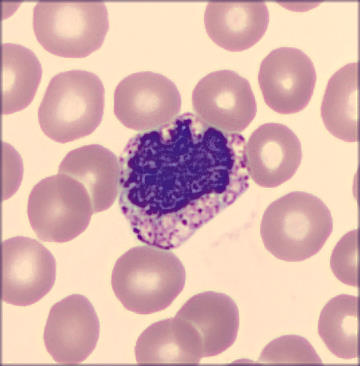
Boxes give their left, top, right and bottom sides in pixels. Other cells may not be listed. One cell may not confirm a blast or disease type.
Peripheral blood smear.
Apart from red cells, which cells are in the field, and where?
Basophil: left=117, top=109, right=250, bottom=251